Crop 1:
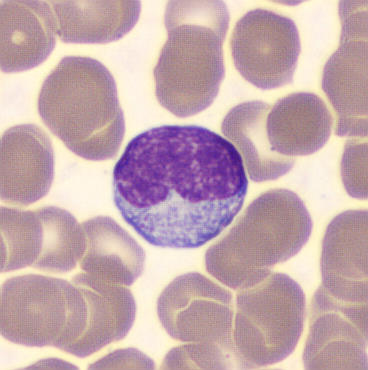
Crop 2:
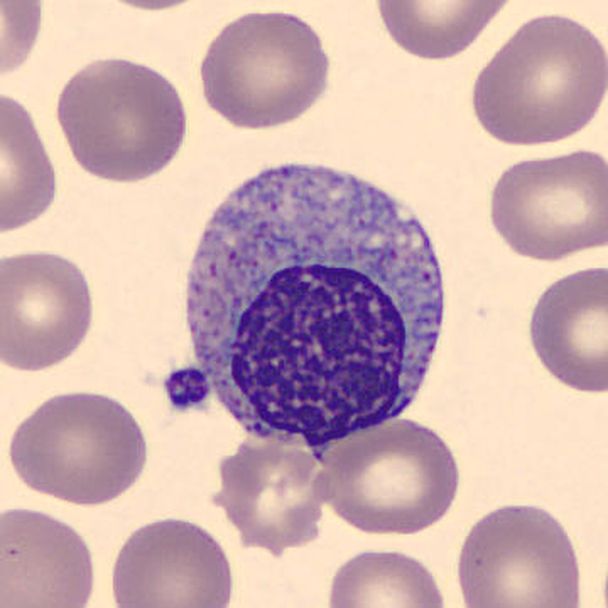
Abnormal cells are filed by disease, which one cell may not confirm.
Separate pictures from peripheral blood smears.
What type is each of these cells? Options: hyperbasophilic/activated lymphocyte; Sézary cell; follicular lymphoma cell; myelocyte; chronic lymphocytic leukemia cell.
Crop 1: hyperbasophilic/activated lymphocyte
Crop 2: myelocyte